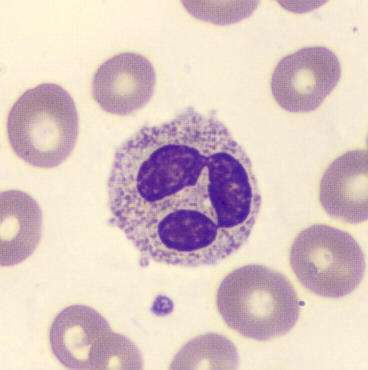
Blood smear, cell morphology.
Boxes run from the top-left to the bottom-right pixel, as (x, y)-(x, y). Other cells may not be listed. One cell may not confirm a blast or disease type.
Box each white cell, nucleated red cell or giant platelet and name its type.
Neutrophil: (103, 108)-(262, 270)